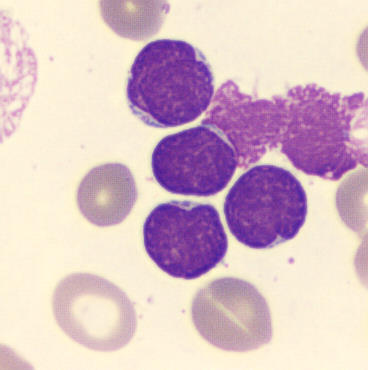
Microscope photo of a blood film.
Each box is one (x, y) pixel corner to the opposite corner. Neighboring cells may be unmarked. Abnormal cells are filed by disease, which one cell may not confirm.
5 cells are marked: follicular lymphoma cell (4) and lysed cell (1).
Follicular lymphoma cell: (123, 36) to (217, 129)
Follicular lymphoma cell: (139, 197) to (229, 279)
Follicular lymphoma cell: (146, 125) to (223, 185)
Lysed cell: (216, 80) to (342, 164)
Follicular lymphoma cell: (229, 141) to (306, 250)